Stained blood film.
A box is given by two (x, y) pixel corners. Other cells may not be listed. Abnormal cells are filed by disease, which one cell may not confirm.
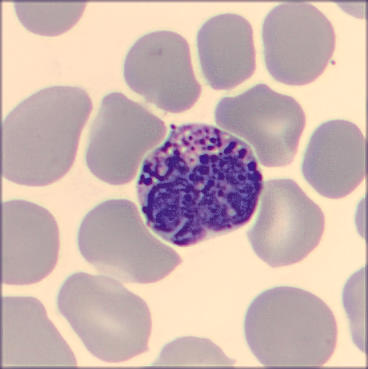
(134, 120)-(265, 247): basophil